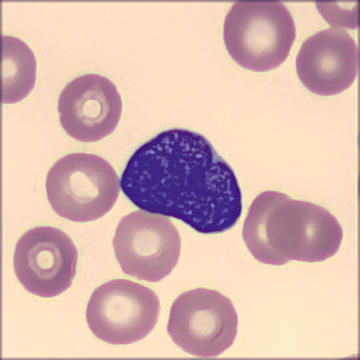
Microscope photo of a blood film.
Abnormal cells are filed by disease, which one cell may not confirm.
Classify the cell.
Undifferentiated blast.